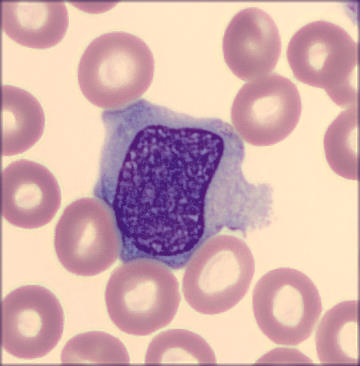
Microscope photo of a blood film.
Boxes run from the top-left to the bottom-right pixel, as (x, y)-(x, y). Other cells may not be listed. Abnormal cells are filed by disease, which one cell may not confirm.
Hyperbasophilic/activated lymphocyte: (92, 99)-(258, 272)